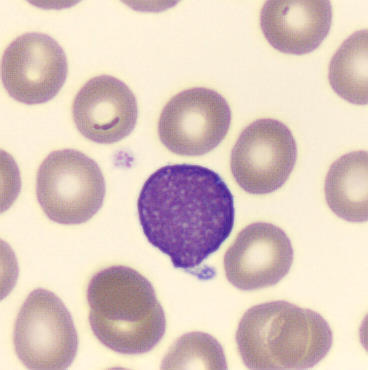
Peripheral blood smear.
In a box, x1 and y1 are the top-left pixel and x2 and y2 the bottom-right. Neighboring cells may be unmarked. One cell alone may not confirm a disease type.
Lymphoblast: x1=134 y1=160 x2=236 y2=272